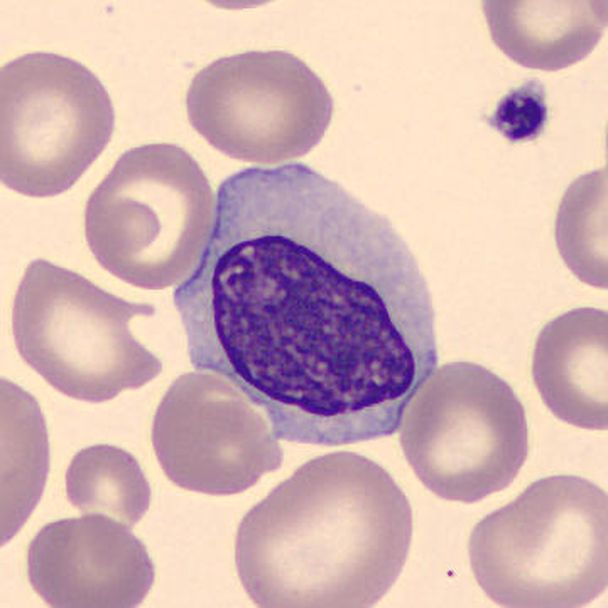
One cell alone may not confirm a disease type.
Blood smear, cell morphology.
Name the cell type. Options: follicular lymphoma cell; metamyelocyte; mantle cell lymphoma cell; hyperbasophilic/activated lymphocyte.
This is a hyperbasophilic/activated lymphocyte.